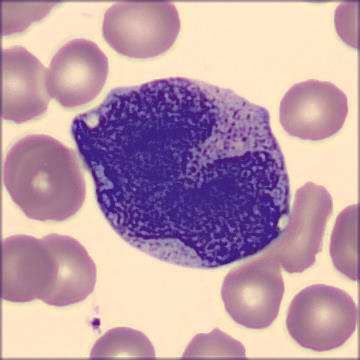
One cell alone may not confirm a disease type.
Stained blood film.
Classified as an acute promyelocytic leukemia (AML-M3) cell.